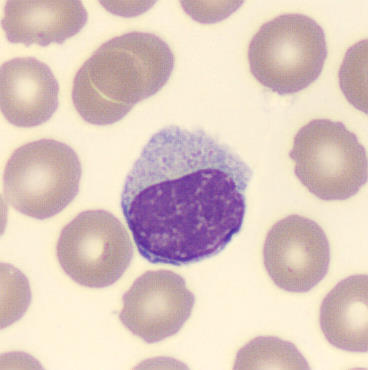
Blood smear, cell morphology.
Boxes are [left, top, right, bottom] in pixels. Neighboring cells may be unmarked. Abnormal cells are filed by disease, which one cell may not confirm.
[118, 123, 253, 269]: large granular lymphocyte